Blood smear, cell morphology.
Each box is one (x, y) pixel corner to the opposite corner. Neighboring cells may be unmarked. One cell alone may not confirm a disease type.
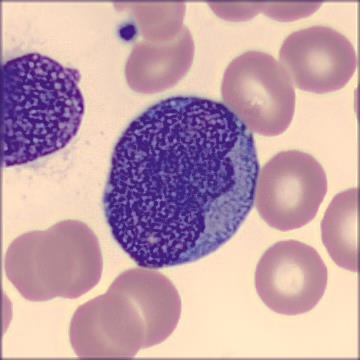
Lysed cell: (0, 33) to (86, 166)
Monoblast: (100, 94) to (259, 268)